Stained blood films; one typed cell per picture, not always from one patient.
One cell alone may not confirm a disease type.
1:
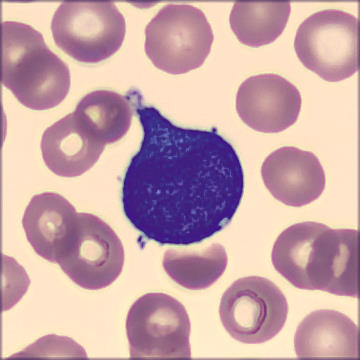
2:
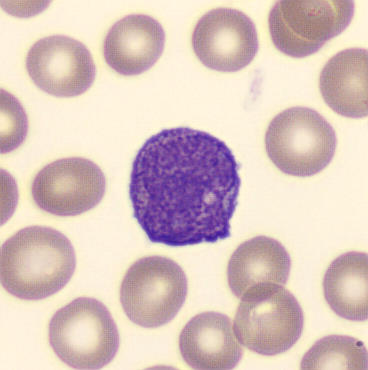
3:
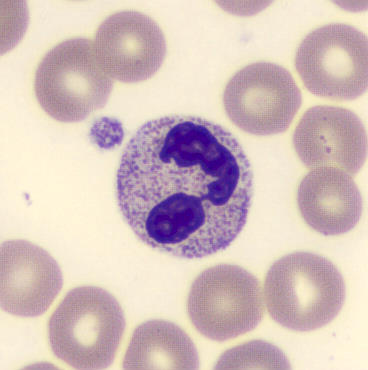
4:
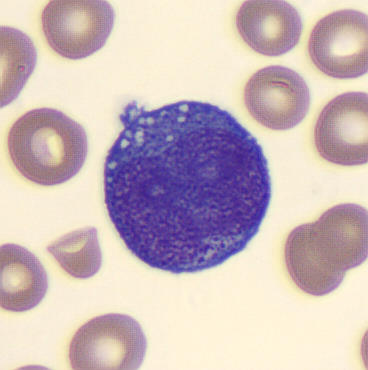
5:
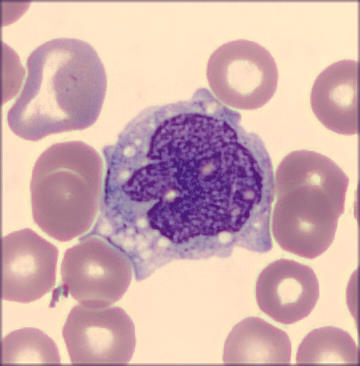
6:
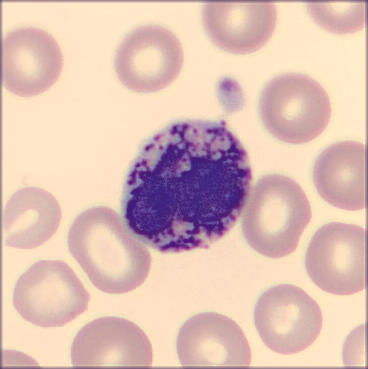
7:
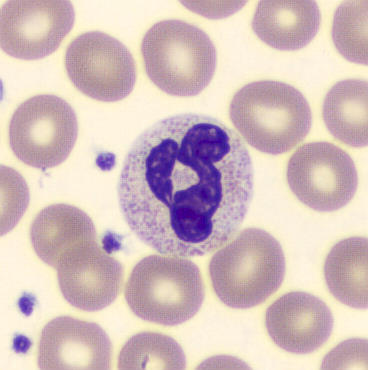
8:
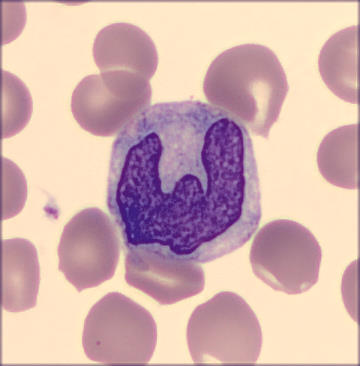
1: lymphoblast
2: acute promyelocytic leukemia (AML-M3) cell
3: neutrophil
4: monoblast
5: monocyte
6: basophil
7: neutrophil
8: monocyte